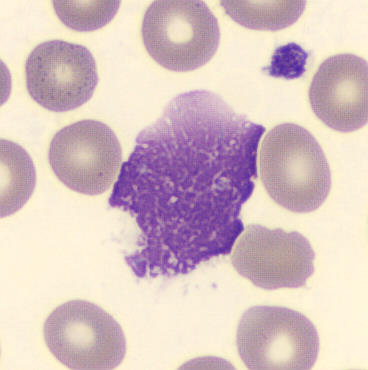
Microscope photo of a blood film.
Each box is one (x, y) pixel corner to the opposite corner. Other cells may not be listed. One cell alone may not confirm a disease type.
Lysed cell: (106, 93) to (260, 285)